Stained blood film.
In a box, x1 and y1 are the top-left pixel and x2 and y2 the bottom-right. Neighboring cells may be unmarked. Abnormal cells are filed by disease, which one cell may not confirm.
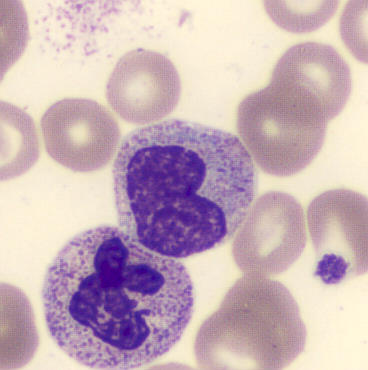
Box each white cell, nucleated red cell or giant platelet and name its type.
Neutrophil: x1=37 y1=224 x2=197 y2=370
Metamyelocyte: x1=110 y1=117 x2=256 y2=261